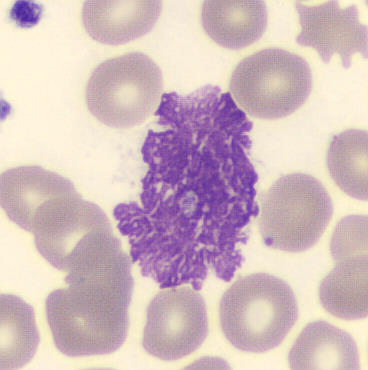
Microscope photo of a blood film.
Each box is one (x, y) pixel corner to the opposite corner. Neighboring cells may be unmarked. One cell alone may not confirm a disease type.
Lysed cell: (114, 83) to (261, 293)